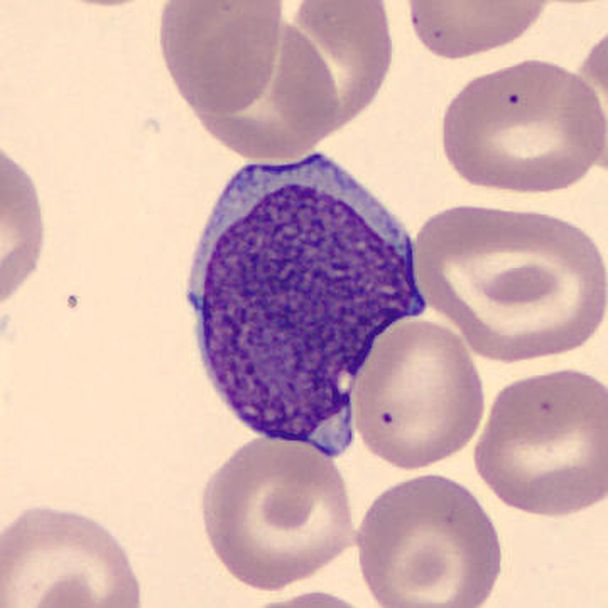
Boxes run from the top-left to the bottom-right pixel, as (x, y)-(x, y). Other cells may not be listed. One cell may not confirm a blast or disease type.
Stained blood film.
Myeloblast: (184, 149)-(423, 455)